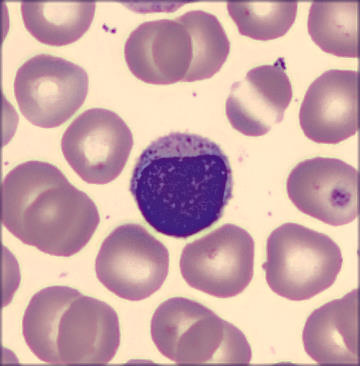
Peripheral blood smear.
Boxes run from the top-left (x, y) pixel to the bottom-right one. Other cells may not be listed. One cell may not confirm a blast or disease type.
(128, 129) to (234, 238): large granular lymphocyte